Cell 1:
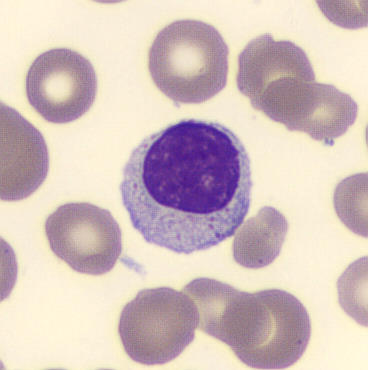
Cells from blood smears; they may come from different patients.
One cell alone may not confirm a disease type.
Large granular lymphocyte.
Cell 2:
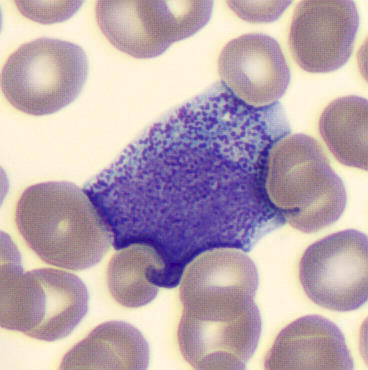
Promyelocyte.
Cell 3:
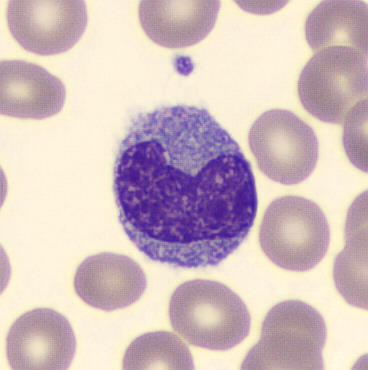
Monocyte.
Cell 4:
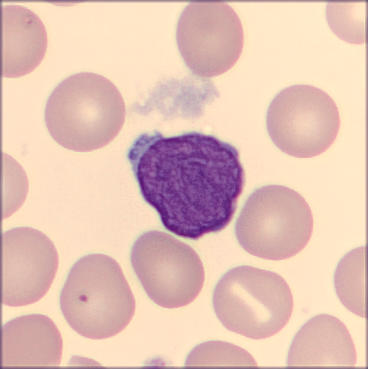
Sézary cell.
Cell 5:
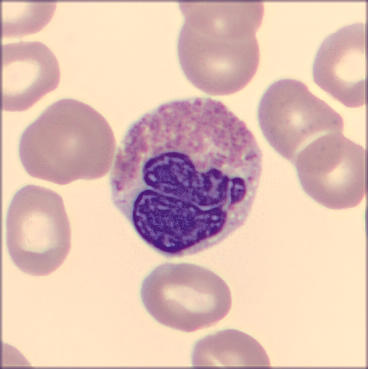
Eosinophil.
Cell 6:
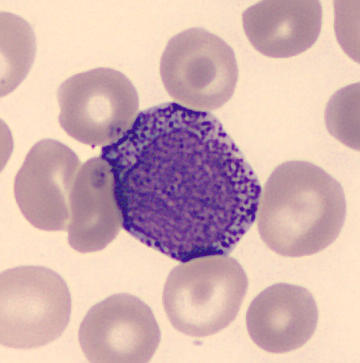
Promyelocyte.